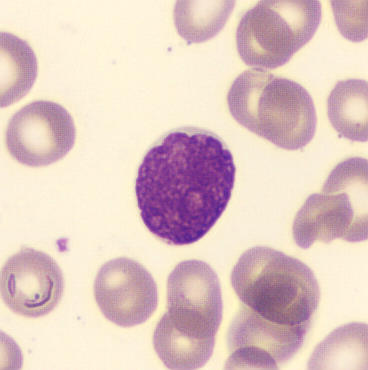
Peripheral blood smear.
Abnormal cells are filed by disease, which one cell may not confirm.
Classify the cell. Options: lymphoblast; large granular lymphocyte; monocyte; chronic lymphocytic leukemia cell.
The cell is a lymphoblast.